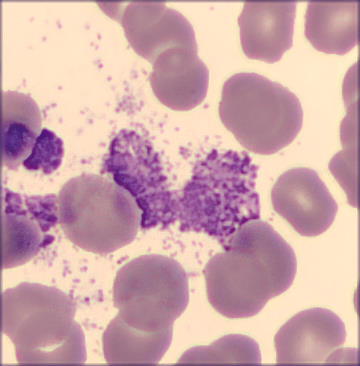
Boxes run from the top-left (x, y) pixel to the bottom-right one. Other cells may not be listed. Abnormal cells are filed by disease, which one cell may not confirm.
Peripheral blood smear.
Lysed cell: (97, 126) to (286, 237)